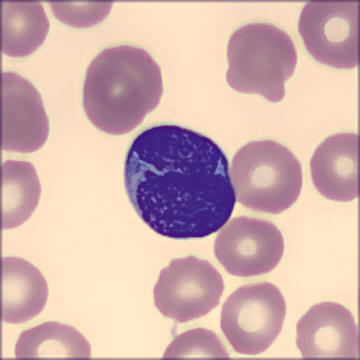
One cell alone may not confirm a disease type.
Peripheral blood smear.
Undifferentiated blast.